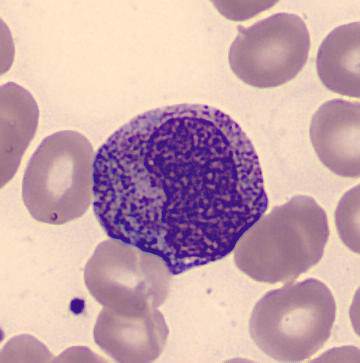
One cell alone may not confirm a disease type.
Peripheral blood smear.
Cell type: promyelocyte.